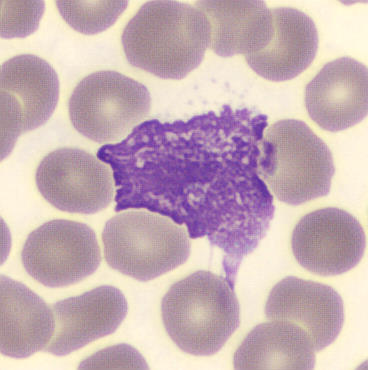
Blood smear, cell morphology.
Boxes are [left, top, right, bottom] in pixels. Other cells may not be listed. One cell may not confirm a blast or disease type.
Lysed cell: [99, 104, 274, 260]